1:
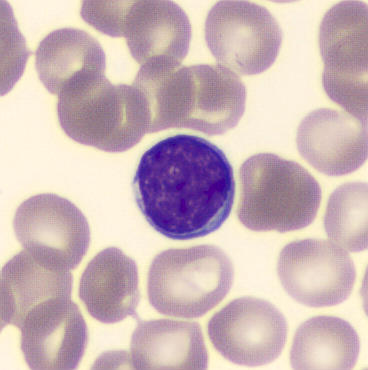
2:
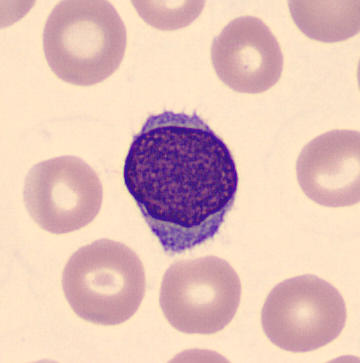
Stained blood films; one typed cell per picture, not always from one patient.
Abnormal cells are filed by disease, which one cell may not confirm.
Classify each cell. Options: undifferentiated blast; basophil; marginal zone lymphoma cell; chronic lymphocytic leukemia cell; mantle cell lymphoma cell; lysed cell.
1: marginal zone lymphoma cell
2: marginal zone lymphoma cell